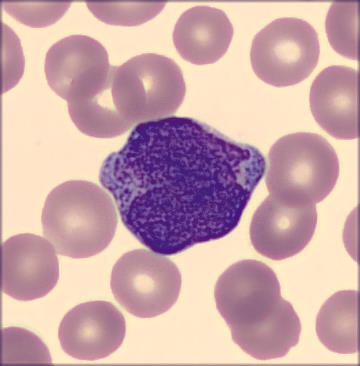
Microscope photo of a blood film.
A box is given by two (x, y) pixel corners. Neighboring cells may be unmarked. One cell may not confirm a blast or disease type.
Acute promyelocytic leukemia (AML-M3) cell: (99, 115)-(264, 257)